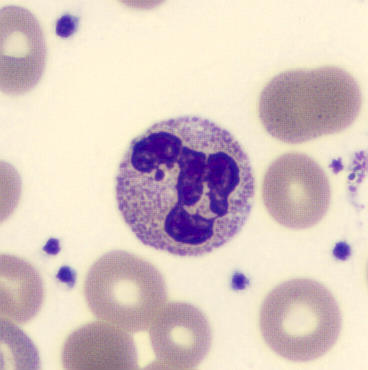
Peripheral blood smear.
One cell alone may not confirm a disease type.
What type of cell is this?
The cell is a neutrophil.